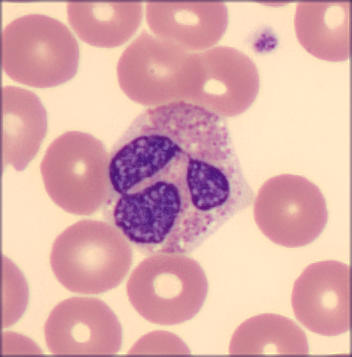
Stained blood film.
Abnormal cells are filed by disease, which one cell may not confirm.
Cell type: eosinophil.